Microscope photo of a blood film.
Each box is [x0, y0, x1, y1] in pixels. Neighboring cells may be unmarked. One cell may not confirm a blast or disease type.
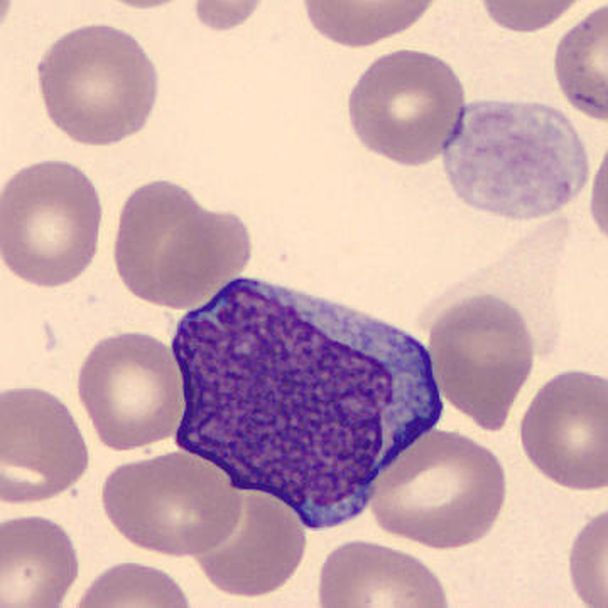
[166, 270, 440, 533]: myeloblast